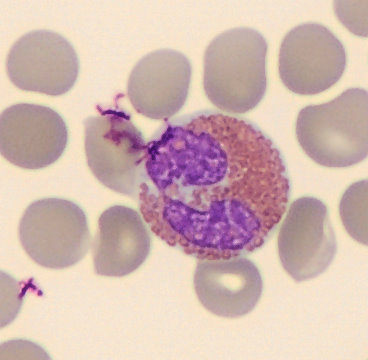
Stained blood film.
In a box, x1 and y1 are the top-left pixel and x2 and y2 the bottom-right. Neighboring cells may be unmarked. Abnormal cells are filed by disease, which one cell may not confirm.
Eosinophil: x1=136 y1=108 x2=293 y2=261